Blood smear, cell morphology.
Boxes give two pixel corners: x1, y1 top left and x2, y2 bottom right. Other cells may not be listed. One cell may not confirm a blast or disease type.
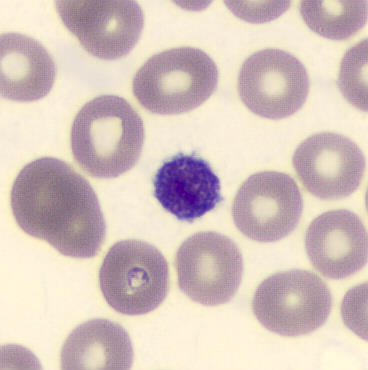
Giant platelet: x1=151 y1=150 x2=223 y2=223